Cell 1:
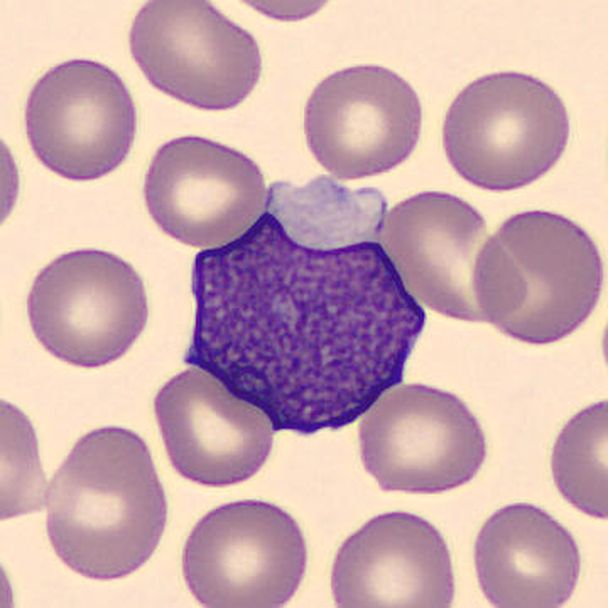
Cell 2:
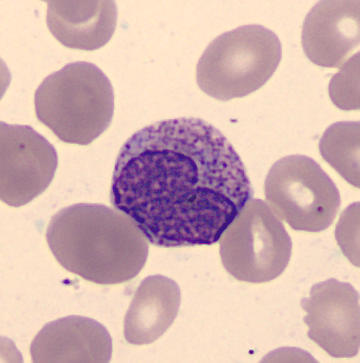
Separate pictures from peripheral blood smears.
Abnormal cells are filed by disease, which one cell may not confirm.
Cell 1: myeloblast
Cell 2: metamyelocyte